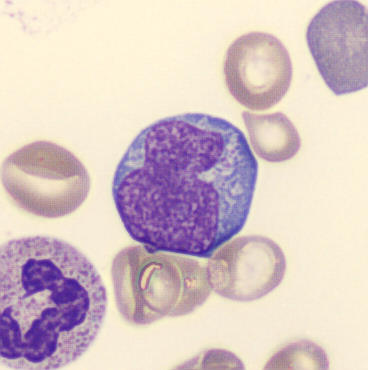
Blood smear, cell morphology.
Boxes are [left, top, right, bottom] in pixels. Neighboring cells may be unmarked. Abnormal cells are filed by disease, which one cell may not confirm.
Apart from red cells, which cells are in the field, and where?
Neutrophil: [1, 229, 120, 359]
Hyperbasophilic/activated lymphocyte: [109, 105, 261, 259]